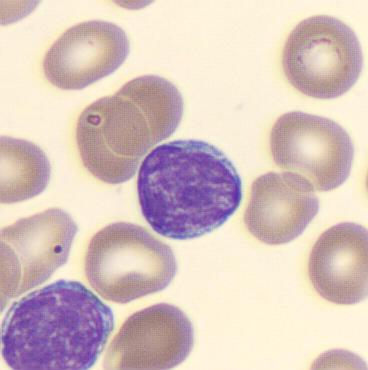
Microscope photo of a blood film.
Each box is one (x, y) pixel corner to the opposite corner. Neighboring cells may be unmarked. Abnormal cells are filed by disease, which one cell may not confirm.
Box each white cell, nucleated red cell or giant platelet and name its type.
Chronic lymphocytic leukemia cell: (1, 277) to (115, 369)
Chronic lymphocytic leukemia cell: (133, 135) to (245, 242)